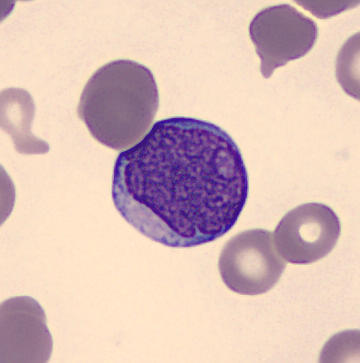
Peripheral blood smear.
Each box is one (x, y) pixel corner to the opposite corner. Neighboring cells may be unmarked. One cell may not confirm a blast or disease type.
Lymphoblast: (108, 115) to (250, 251)